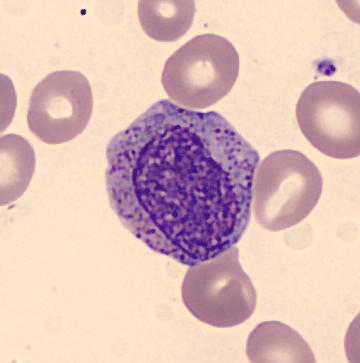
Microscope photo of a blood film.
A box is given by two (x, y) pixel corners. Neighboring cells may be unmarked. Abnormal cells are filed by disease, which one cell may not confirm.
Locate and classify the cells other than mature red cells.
Myelocyte: (103, 99)-(258, 266)